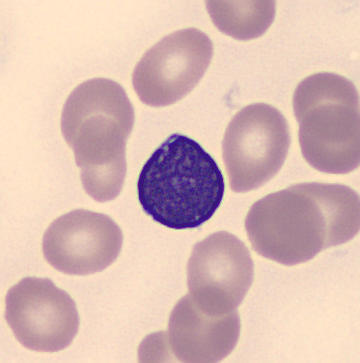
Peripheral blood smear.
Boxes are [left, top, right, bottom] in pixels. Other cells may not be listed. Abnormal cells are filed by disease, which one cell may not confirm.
Lymphocyte: [135, 130, 224, 230]